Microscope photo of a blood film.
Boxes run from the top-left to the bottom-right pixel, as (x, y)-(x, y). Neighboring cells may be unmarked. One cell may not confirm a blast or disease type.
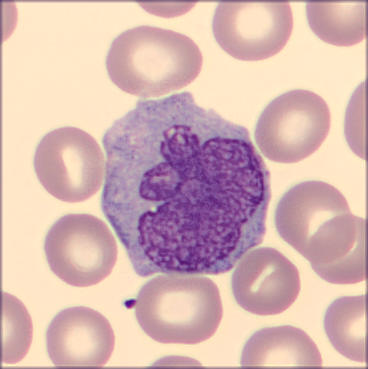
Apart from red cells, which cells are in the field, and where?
Monocyte: (96, 89)-(273, 279)